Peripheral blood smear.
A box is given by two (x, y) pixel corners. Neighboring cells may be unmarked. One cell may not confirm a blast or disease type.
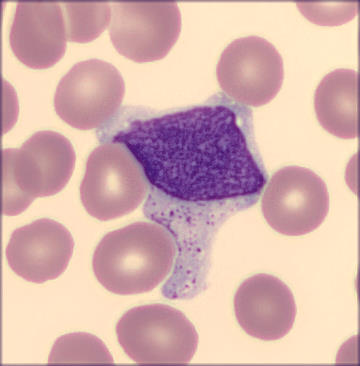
Large granular lymphocyte: (120, 96)-(264, 295)